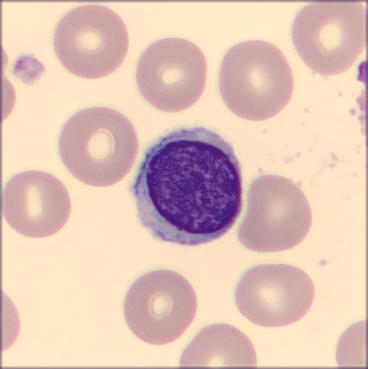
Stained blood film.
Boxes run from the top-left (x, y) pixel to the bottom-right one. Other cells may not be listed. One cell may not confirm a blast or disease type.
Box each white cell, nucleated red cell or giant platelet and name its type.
Chronic lymphocytic leukemia cell: (131, 123) to (244, 248)